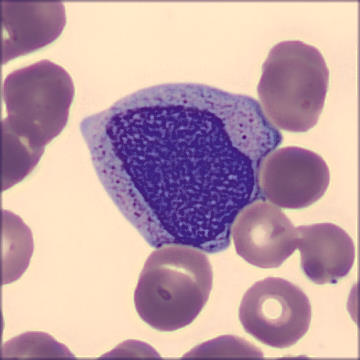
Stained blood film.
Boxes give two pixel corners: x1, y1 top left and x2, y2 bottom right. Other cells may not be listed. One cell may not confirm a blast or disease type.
Acute promyelocytic leukemia (AML-M3) cell: x1=82 y1=79 x2=281 y2=254